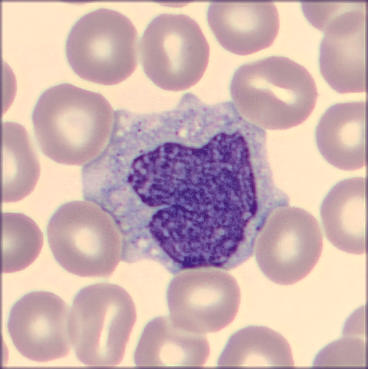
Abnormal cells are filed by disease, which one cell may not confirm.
Microscope photo of a blood film.
Monocyte.